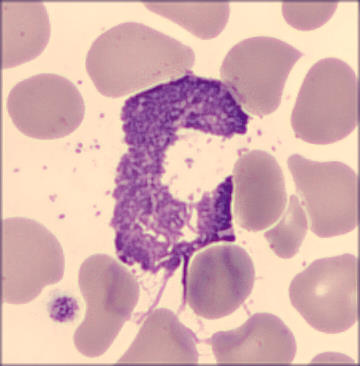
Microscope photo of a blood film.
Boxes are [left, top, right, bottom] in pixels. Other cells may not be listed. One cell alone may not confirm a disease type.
Lysed cell: [110, 68, 252, 275]